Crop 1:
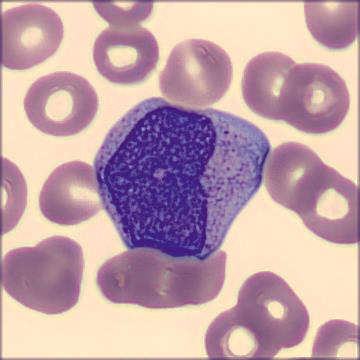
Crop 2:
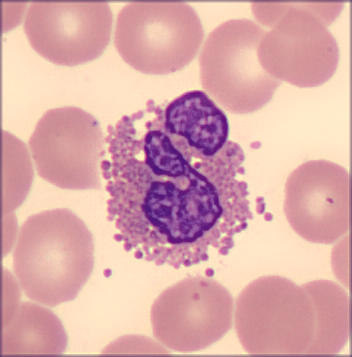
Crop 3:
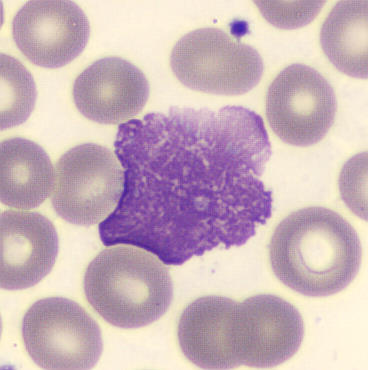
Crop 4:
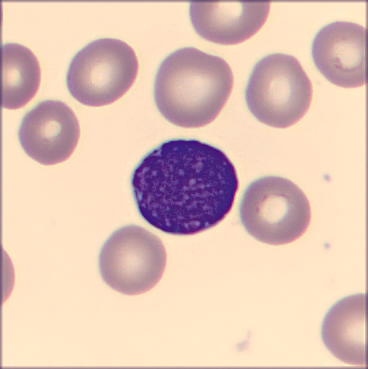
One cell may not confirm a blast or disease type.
Stained blood films; one typed cell per picture, not always from one patient.
Crop 1: acute promyelocytic leukemia (AML-M3) cell
Crop 2: eosinophil
Crop 3: lysed cell
Crop 4: lymphoblast